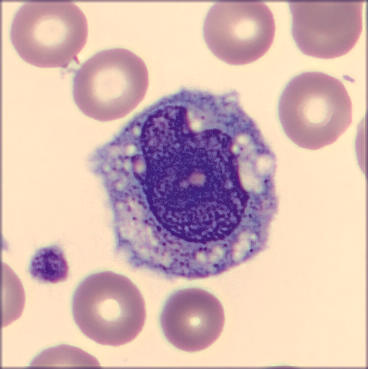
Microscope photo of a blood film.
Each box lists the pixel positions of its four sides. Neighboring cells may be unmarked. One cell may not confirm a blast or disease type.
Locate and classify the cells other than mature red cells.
Monocyte: left=87, top=85, right=276, bottom=282